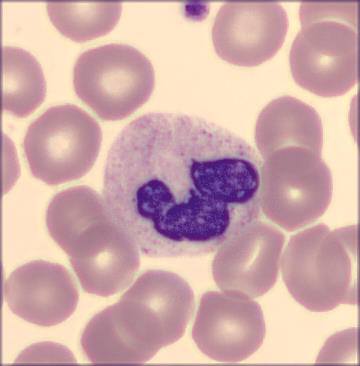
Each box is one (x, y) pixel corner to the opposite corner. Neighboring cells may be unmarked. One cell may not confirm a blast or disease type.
Peripheral blood smear.
Neutrophil: (100, 110) to (261, 259)